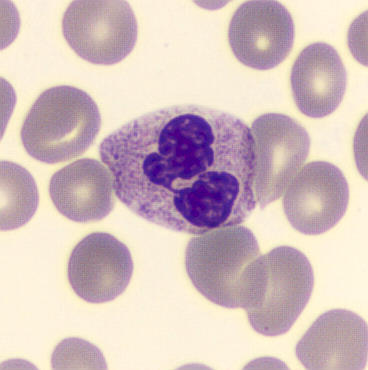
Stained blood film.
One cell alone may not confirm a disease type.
Cell type: neutrophil.